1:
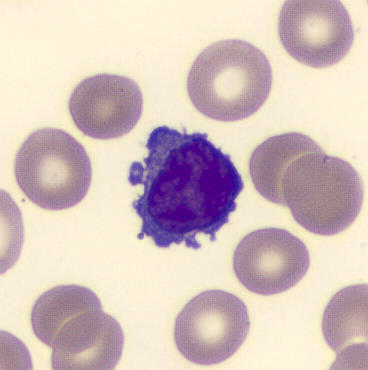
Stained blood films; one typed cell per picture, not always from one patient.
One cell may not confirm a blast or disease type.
Lymphocyte.
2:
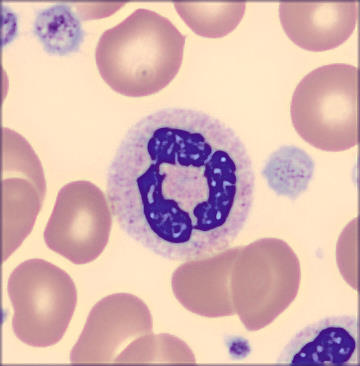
Neutrophil.